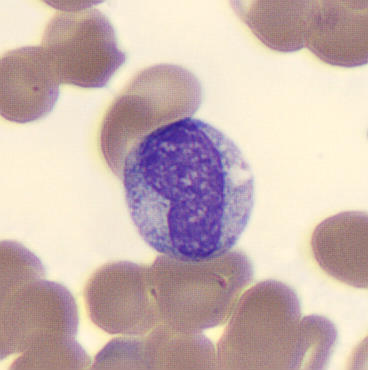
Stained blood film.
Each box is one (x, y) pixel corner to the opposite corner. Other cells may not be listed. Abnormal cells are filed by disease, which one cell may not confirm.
(119, 112) to (261, 266): metamyelocyte